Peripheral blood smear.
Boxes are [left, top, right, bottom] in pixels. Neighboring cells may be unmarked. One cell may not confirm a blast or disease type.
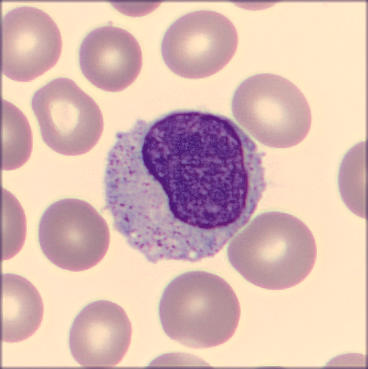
Large granular lymphocyte: [101, 107, 264, 265]